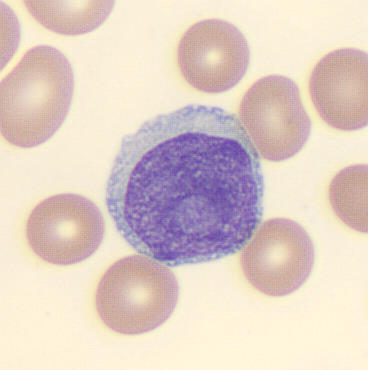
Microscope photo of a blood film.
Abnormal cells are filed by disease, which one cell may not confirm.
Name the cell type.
This is a mantle cell lymphoma cell.